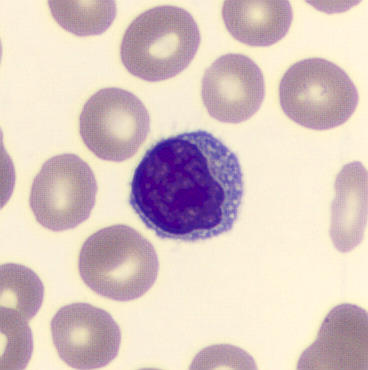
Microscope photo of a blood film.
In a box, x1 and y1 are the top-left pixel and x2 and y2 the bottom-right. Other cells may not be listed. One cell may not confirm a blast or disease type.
Lymphocyte: x1=128 y1=126 x2=247 y2=243